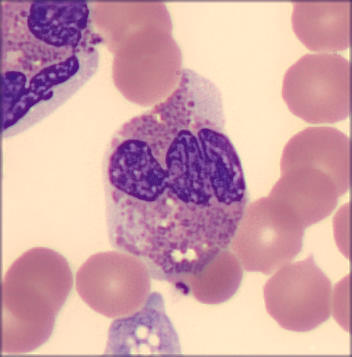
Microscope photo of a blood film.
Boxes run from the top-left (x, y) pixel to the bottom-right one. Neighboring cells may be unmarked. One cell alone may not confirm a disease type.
Eosinophil: (1, 0) to (99, 143)
Eosinophil: (98, 67) to (249, 299)
Eosinophil: (102, 291) to (183, 356)
3 cells are marked: eosinophil (3).